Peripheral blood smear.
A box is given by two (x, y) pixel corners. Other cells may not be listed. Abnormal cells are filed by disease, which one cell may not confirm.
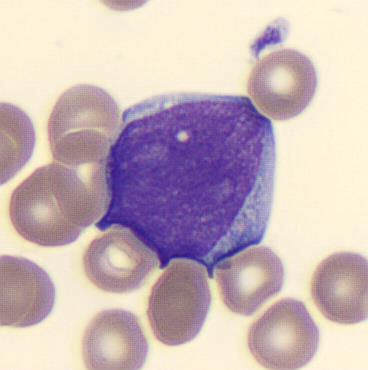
(97, 88)-(281, 275): undifferentiated blast